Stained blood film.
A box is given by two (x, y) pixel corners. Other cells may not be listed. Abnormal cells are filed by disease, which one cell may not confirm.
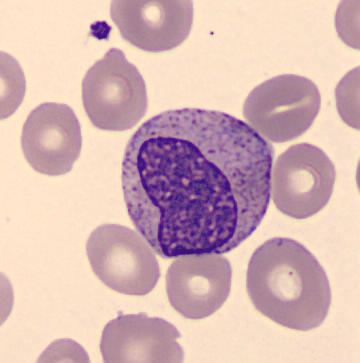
Metamyelocyte: (119, 104)-(271, 258)